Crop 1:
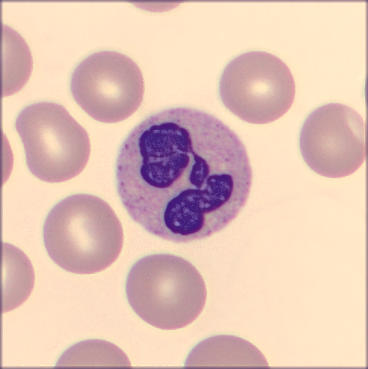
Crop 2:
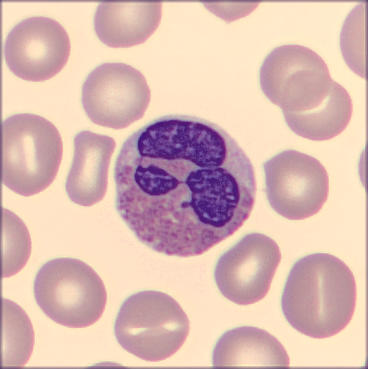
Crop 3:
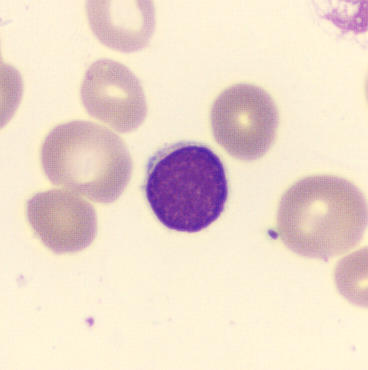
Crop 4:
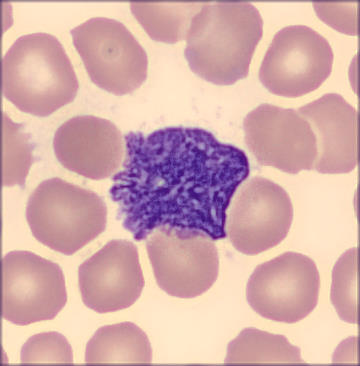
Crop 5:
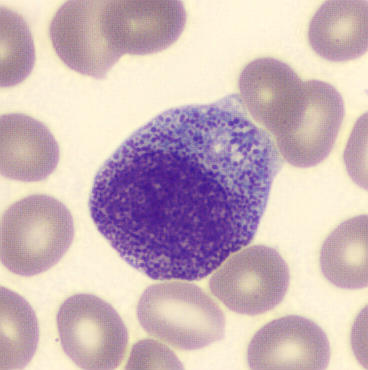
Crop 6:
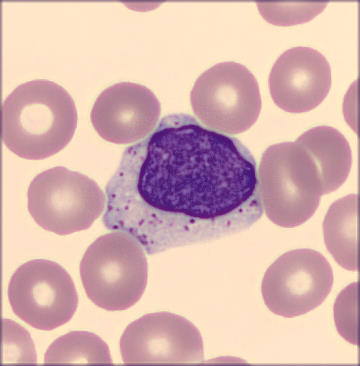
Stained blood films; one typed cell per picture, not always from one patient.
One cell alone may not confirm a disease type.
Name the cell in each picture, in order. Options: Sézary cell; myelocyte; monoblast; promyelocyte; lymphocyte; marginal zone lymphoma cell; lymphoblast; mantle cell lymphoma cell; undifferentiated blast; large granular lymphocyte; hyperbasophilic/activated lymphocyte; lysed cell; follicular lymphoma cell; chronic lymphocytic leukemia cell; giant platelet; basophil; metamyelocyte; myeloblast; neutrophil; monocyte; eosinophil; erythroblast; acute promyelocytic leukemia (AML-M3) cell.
Crop 1: neutrophil
Crop 2: eosinophil
Crop 3: follicular lymphoma cell
Crop 4: lysed cell
Crop 5: promyelocyte
Crop 6: large granular lymphocyte